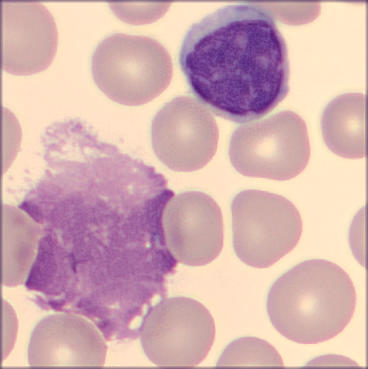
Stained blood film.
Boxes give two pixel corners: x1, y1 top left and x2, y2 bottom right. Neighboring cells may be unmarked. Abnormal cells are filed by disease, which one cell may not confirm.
x1=17 y1=138 x2=178 y2=343: lysed cell
x1=178 y1=4 x2=290 y2=123: chronic lymphocytic leukemia cell